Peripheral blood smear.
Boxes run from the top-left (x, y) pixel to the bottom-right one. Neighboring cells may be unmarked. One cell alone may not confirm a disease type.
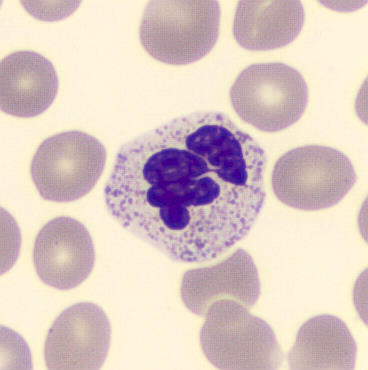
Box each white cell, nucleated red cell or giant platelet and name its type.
Neutrophil: (103, 107) to (269, 265)